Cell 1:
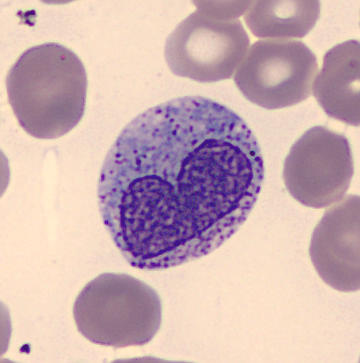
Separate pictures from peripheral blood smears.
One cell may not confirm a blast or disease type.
Metamyelocyte.
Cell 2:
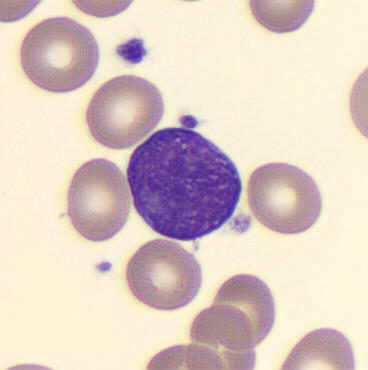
Lymphoblast.
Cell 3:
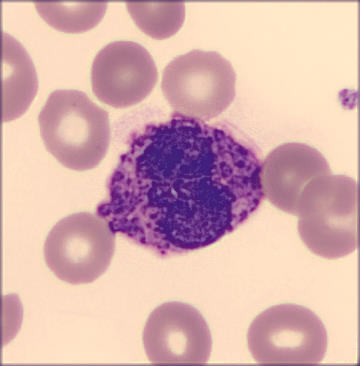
Basophil.
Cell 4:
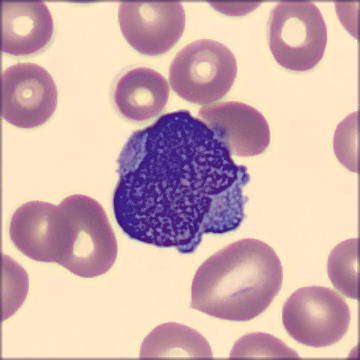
Acute promyelocytic leukemia (AML-M3) cell.